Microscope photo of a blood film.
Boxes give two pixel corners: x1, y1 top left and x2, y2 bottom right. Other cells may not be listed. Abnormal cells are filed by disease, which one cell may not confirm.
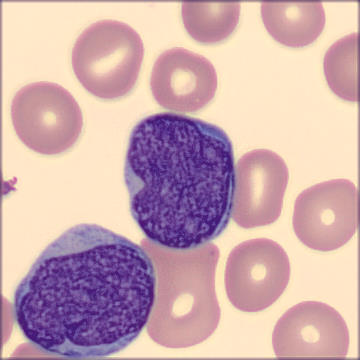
Undifferentiated blast: x1=12 y1=223 x2=156 y2=360
Undifferentiated blast: x1=122 y1=112 x2=236 y2=250